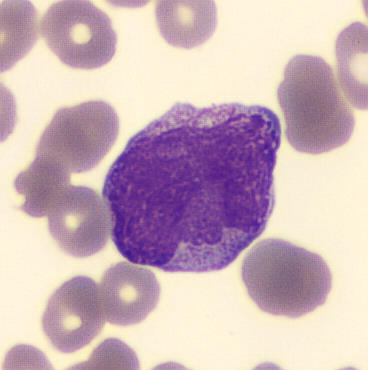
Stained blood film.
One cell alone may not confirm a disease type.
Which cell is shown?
Acute promyelocytic leukemia (AML-M3) cell.